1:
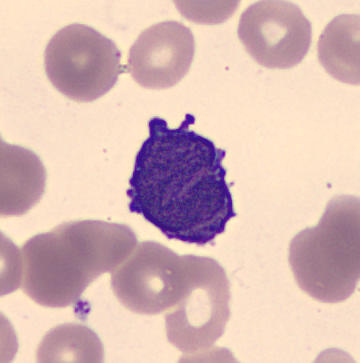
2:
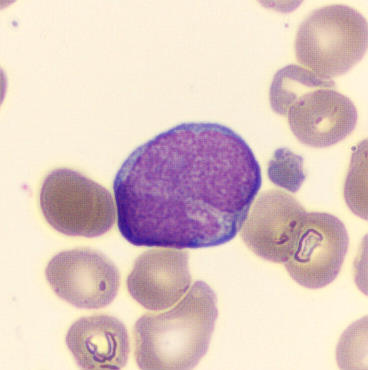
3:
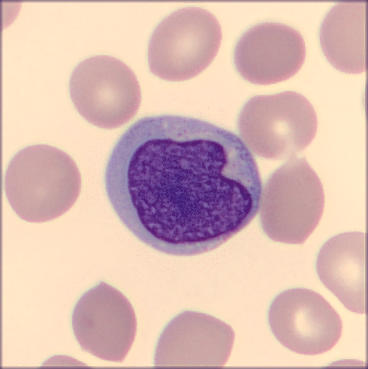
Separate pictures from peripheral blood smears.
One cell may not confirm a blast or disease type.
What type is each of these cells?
1: acute promyelocytic leukemia (AML-M3) cell
2: acute promyelocytic leukemia (AML-M3) cell
3: hyperbasophilic/activated lymphocyte